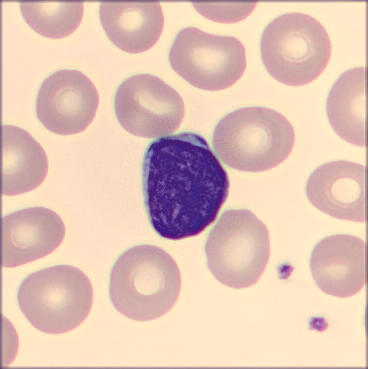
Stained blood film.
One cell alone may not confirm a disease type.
Cell type: chronic lymphocytic leukemia cell.